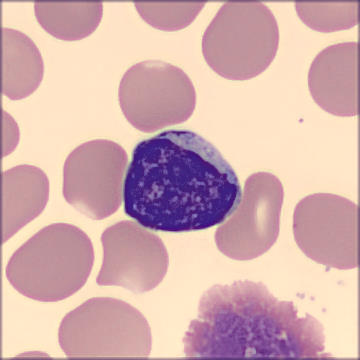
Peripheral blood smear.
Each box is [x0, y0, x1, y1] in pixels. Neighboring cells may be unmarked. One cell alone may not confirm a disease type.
[122, 127, 241, 234]: chronic lymphocytic leukemia cell
[155, 282, 323, 360]: lysed cell